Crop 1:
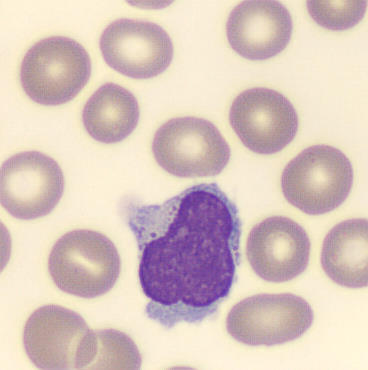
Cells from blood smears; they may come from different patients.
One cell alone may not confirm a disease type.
Large granular lymphocyte.
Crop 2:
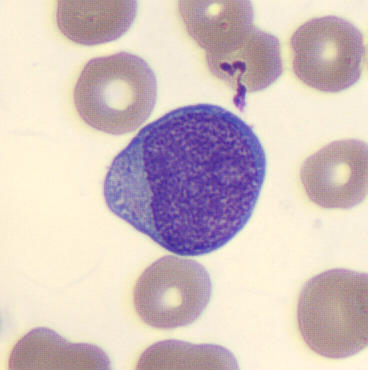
Myeloblast.